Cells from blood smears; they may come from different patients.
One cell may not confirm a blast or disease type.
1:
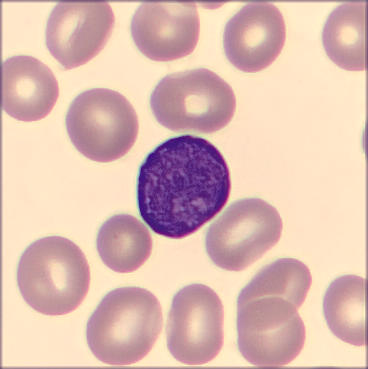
Lymphoblast.
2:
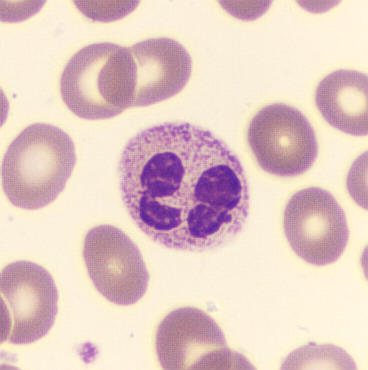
Neutrophil.
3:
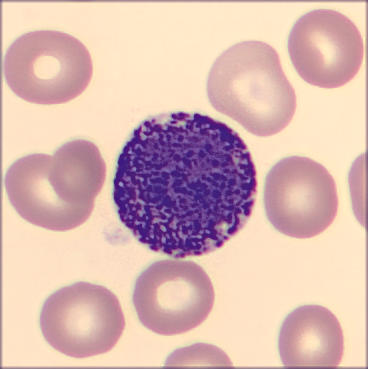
Basophil.
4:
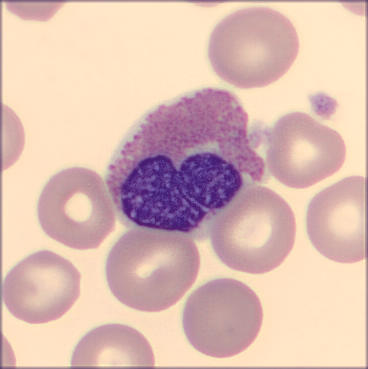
Eosinophil.